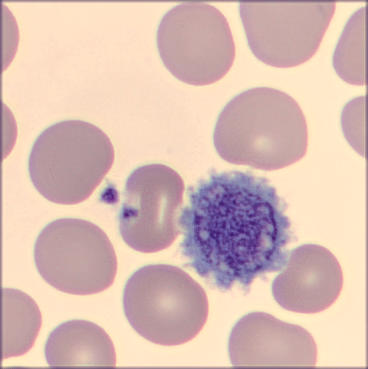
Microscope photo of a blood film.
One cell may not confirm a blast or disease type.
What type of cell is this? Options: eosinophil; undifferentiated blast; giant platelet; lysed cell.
The cell is a giant platelet.